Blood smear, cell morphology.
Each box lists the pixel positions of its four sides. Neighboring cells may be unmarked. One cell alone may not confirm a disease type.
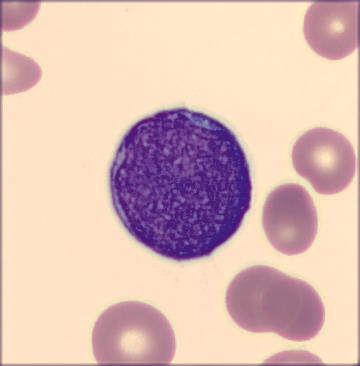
Lymphoblast: left=104, top=105, right=252, bottom=263